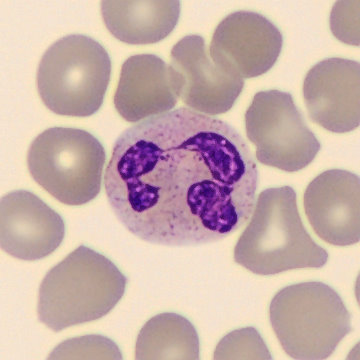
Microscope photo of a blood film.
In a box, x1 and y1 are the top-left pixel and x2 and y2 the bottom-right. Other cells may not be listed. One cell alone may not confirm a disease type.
Neutrophil: x1=102 y1=105 x2=259 y2=249